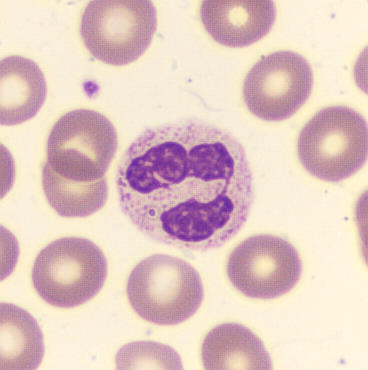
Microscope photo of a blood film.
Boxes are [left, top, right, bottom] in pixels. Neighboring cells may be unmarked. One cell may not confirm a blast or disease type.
Neutrophil: [116, 118, 257, 253]